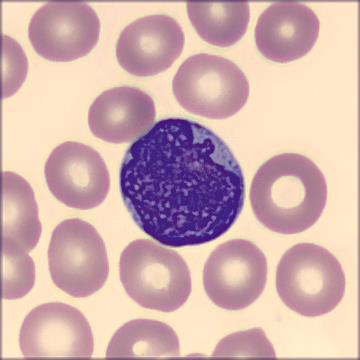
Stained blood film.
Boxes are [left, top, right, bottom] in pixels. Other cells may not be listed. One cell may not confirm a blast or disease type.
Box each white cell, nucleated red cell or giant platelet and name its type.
Undifferentiated blast: [117, 115, 247, 250]